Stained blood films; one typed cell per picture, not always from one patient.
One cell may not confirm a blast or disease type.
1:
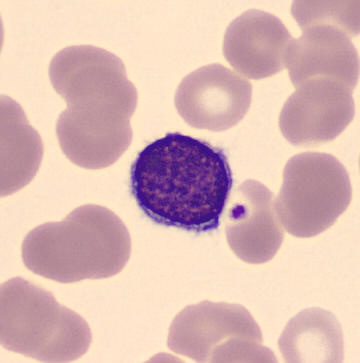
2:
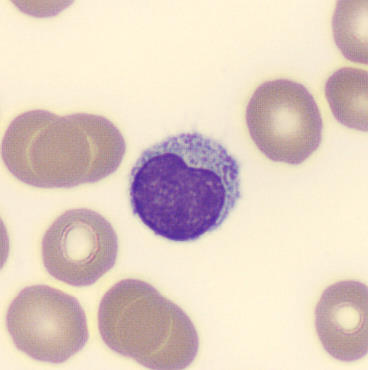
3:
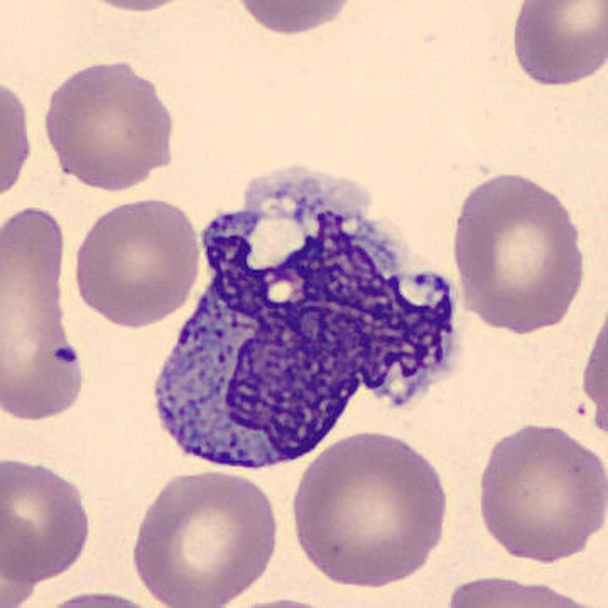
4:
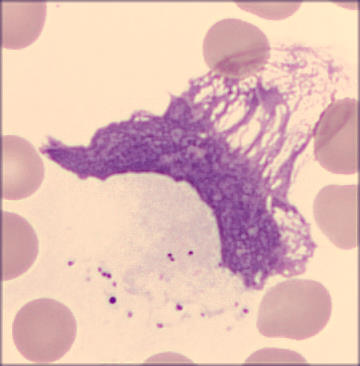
1: lymphocyte
2: large granular lymphocyte
3: monocyte
4: lysed cell